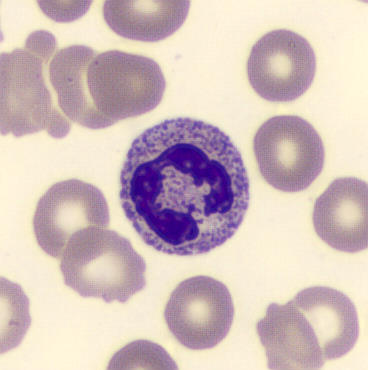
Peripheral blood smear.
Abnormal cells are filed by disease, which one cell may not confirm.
Neutrophil.